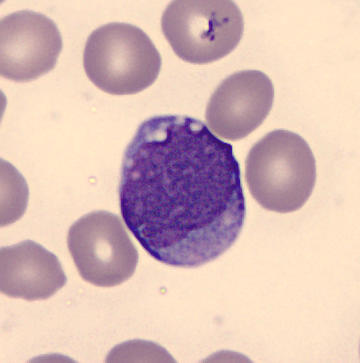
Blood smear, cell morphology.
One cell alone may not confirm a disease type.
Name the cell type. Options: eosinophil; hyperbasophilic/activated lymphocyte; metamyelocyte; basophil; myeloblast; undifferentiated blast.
This is an undifferentiated blast.